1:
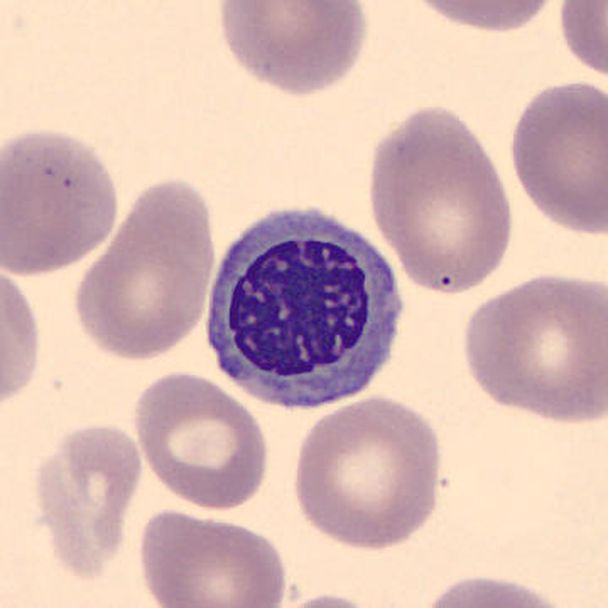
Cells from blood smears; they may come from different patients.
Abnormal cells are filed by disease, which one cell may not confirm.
Erythroblast.
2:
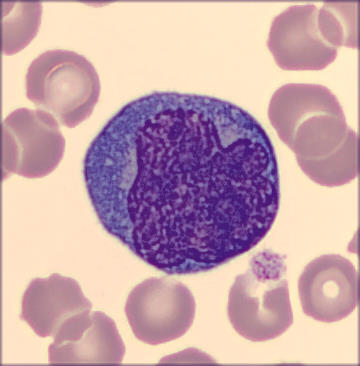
Hyperbasophilic/activated lymphocyte.
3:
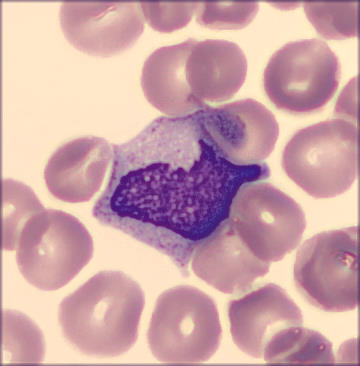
Metamyelocyte.
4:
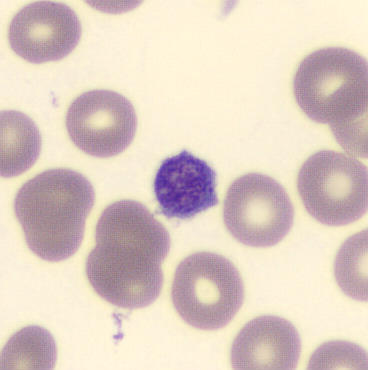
Giant platelet.